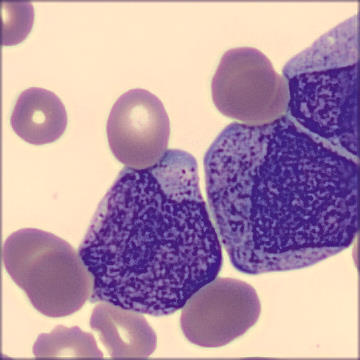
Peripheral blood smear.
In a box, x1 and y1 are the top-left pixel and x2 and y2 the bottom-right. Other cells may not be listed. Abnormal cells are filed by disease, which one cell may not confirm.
Acute promyelocytic leukemia (AML-M3) cell: x1=78 y1=150 x2=224 y2=317
Acute promyelocytic leukemia (AML-M3) cell: x1=201 y1=108 x2=359 y2=300